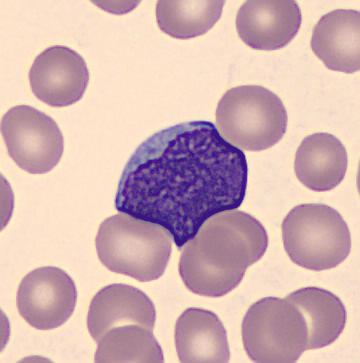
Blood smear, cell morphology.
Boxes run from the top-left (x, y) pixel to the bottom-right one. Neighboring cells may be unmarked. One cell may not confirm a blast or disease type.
Lymphoblast: (113, 118) to (249, 247)